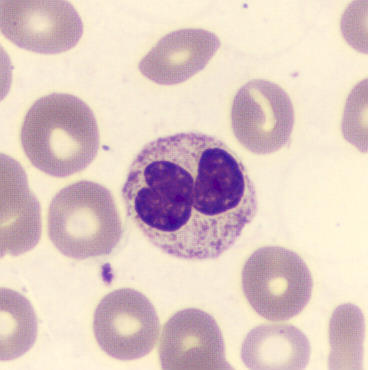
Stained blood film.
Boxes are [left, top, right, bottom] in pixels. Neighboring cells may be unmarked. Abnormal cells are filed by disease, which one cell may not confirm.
Neutrophil: [121, 127, 259, 263]